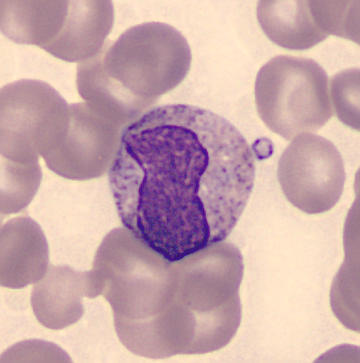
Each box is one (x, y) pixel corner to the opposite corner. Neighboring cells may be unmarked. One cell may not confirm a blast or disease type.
Microscope photo of a blood film.
(108, 105) to (254, 264): metamyelocyte